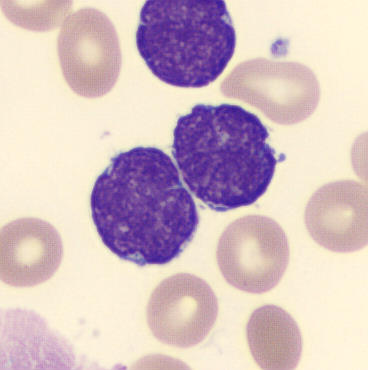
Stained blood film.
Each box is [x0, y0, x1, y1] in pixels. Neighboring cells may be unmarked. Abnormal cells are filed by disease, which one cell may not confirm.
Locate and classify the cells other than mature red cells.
3 cells are marked: mantle cell lymphoma cell (3).
Mantle cell lymphoma cell: [87, 143, 200, 270]
Mantle cell lymphoma cell: [134, 0, 237, 89]
Mantle cell lymphoma cell: [170, 99, 276, 212]